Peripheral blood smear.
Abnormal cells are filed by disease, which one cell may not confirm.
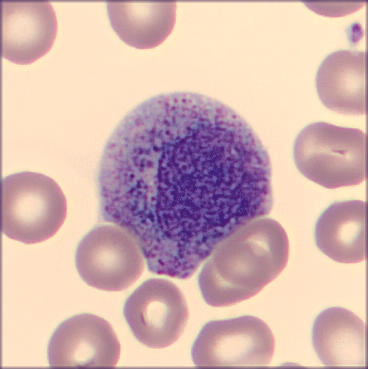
This is a myelocyte.